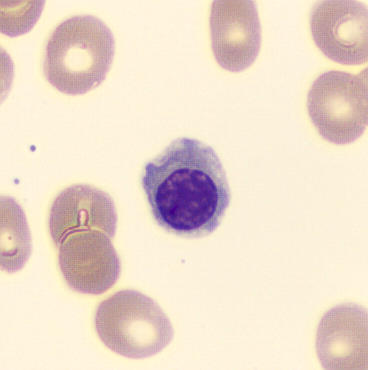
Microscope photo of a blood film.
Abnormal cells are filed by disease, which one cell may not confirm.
Erythroblast.